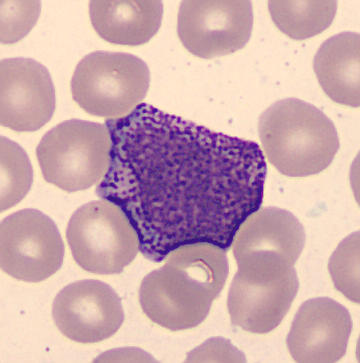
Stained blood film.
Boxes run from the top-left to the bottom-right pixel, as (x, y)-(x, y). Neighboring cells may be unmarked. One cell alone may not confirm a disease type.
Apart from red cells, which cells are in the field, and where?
Promyelocyte: (97, 103)-(266, 262)